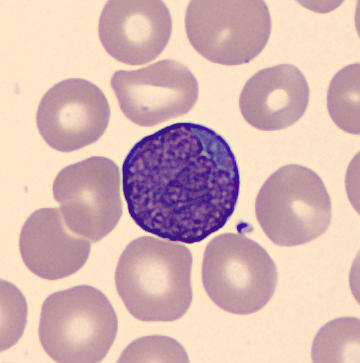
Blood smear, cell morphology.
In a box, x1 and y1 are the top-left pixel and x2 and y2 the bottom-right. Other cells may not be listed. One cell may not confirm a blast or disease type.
x1=120 y1=120 x2=242 y2=244: lymphoblast